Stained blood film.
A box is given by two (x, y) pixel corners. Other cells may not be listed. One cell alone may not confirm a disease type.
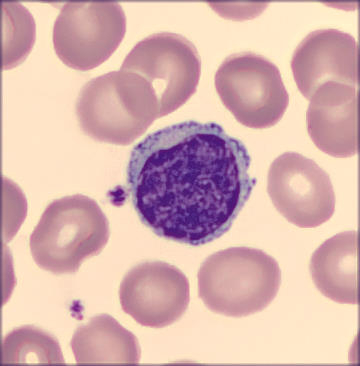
(126, 118)-(255, 247): chronic lymphocytic leukemia cell